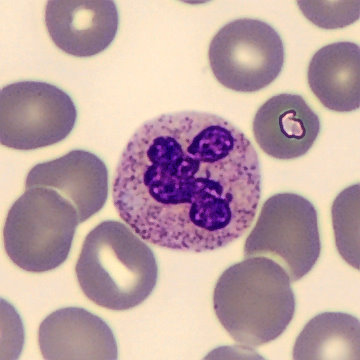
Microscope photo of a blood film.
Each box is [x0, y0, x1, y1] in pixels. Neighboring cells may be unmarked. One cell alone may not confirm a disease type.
Neutrophil: [110, 108, 265, 255]